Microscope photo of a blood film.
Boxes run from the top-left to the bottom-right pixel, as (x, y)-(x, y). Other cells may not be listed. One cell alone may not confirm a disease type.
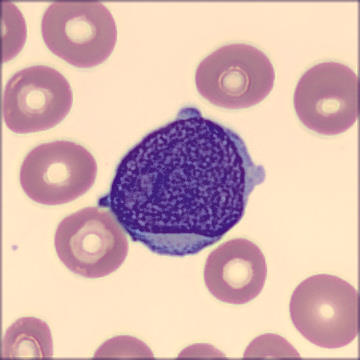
(104, 106)-(262, 258): lymphoblast